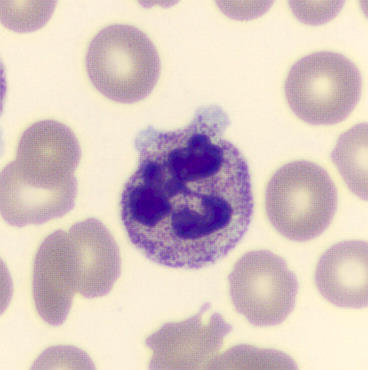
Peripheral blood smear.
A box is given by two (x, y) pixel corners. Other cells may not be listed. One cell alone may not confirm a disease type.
(116, 107)-(259, 272): neutrophil